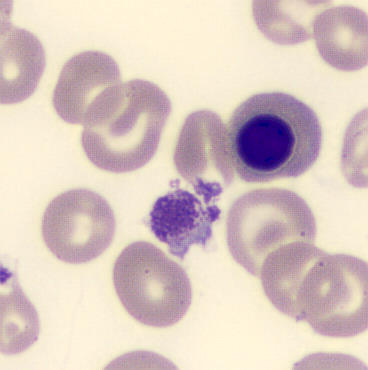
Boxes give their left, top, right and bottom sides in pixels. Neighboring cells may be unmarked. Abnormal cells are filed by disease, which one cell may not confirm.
Microscope photo of a blood film.
Giant platelet: left=144, top=186, right=220, bottom=259
Erythroblast: left=216, top=70, right=323, bottom=193